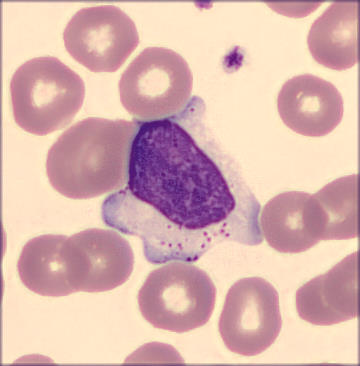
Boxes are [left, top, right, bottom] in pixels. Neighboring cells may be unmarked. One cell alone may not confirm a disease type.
Stained blood film.
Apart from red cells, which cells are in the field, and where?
Large granular lymphocyte: [106, 96, 258, 265]